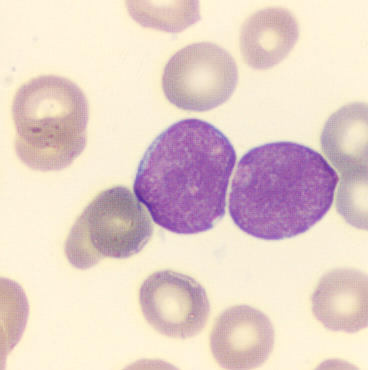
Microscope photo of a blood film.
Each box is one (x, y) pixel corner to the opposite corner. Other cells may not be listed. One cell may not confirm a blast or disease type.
Lymphoblast: (130, 115) to (238, 237)
Lymphoblast: (227, 138) to (337, 242)